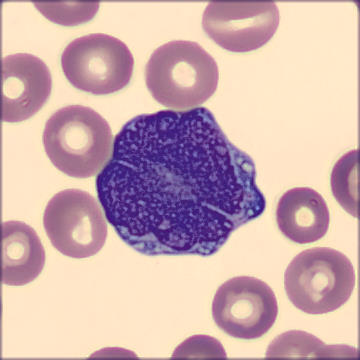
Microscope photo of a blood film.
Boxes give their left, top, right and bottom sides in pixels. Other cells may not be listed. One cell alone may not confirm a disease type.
Acute promyelocytic leukemia (AML-M3) cell: left=93, top=105, right=262, bottom=260